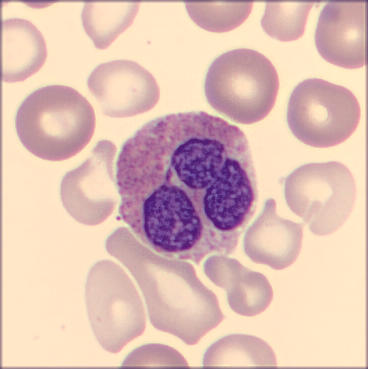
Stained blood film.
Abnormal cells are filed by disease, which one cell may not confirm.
Classified as an eosinophil.